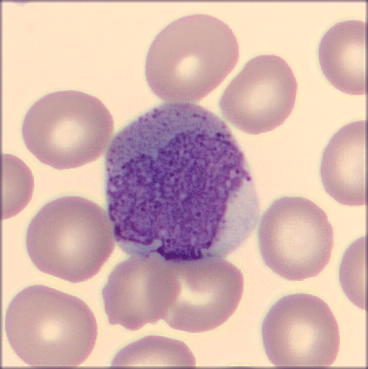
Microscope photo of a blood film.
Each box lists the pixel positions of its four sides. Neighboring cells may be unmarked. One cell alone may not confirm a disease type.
Monocyte: left=102, top=103, right=257, bottom=266